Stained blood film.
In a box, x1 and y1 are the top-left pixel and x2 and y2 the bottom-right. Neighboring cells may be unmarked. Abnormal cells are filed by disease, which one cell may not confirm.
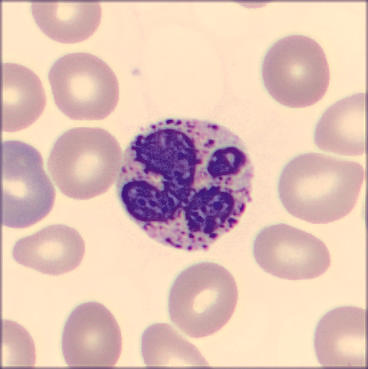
Basophil: x1=116 y1=115 x2=255 y2=253